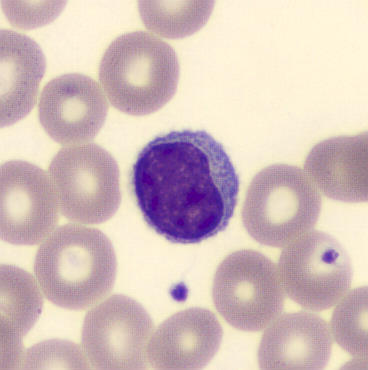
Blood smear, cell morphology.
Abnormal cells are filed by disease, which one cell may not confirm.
Cell type: lymphocyte.